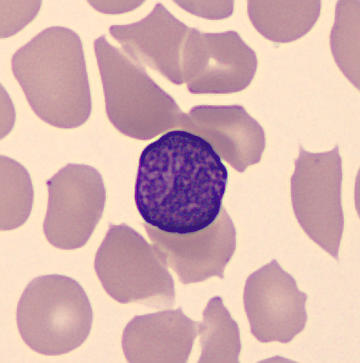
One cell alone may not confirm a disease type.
Peripheral blood smear.
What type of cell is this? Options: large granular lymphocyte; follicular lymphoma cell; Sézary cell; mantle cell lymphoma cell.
Follicular lymphoma cell.